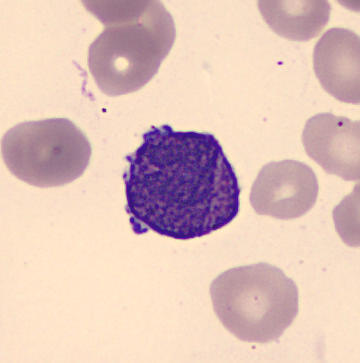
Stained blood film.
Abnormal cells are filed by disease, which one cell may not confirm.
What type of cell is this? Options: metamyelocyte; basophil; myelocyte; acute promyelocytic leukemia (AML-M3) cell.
Acute promyelocytic leukemia (AML-M3) cell.